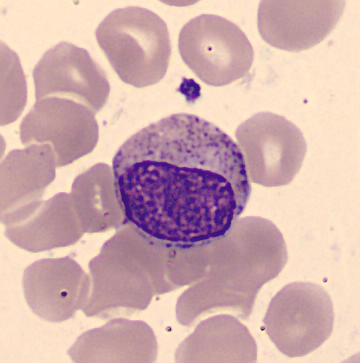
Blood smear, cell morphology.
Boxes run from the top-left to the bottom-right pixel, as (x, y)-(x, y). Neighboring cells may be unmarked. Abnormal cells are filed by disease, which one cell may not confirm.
(110, 113)-(252, 251): myelocyte